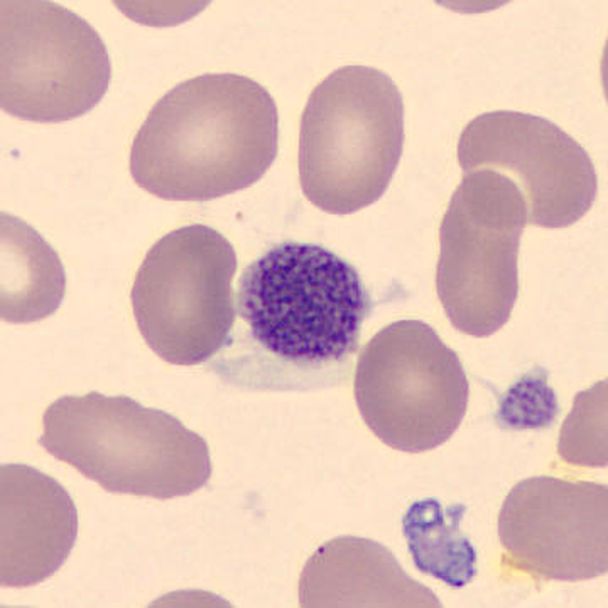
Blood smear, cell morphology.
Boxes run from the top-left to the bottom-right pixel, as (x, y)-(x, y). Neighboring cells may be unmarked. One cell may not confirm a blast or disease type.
Giant platelet: (231, 235)-(371, 387)